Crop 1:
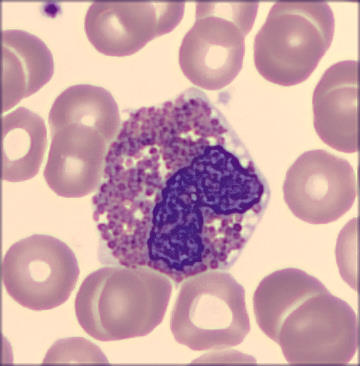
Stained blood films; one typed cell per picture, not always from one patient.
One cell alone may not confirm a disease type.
Eosinophil.
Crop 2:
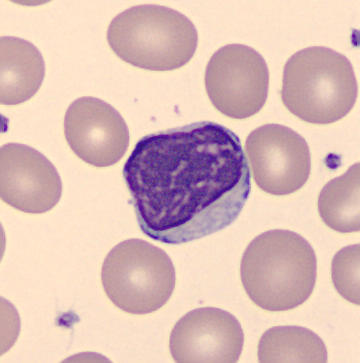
Chronic lymphocytic leukemia cell.
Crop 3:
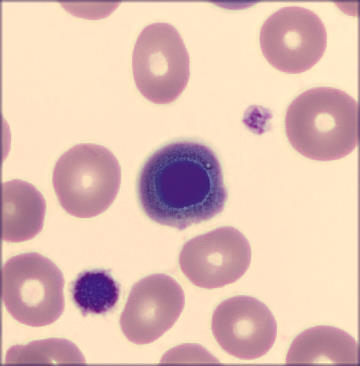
Erythroblast.
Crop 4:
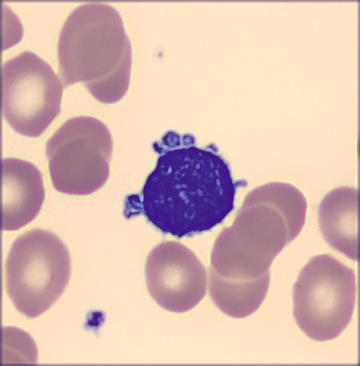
Lymphocyte.